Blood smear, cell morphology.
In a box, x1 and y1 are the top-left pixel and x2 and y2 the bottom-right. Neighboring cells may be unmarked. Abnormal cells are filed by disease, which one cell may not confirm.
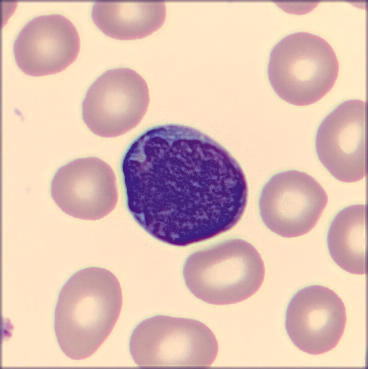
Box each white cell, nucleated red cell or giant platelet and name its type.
Lymphoblast: x1=119 y1=122 x2=248 y2=248